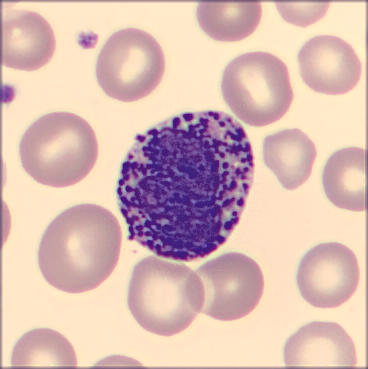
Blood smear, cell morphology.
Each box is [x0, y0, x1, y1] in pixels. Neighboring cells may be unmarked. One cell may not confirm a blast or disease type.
Basophil: [115, 108, 256, 262]